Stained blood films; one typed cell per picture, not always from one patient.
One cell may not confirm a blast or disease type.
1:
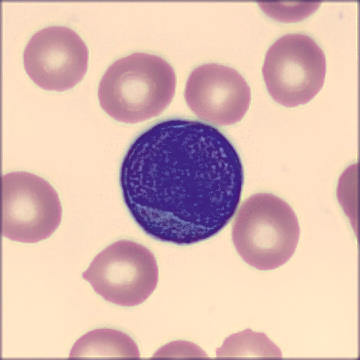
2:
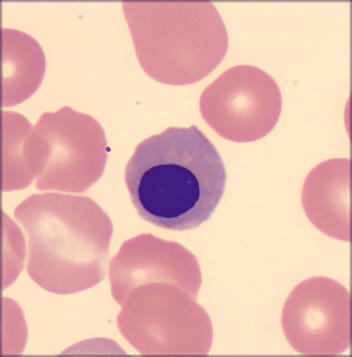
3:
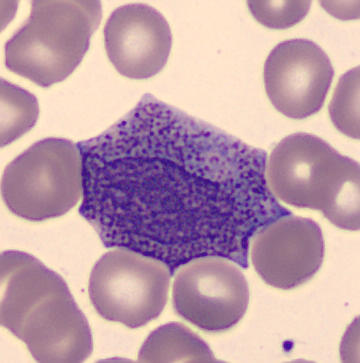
1: acute promyelocytic leukemia (AML-M3) cell
2: erythroblast
3: promyelocyte